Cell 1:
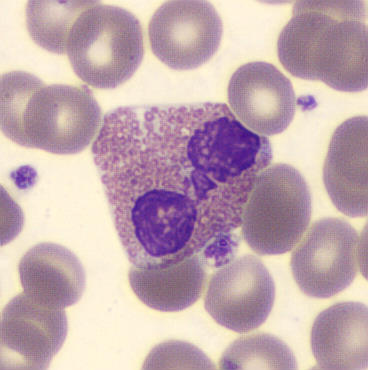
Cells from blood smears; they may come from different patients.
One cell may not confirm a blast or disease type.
Eosinophil.
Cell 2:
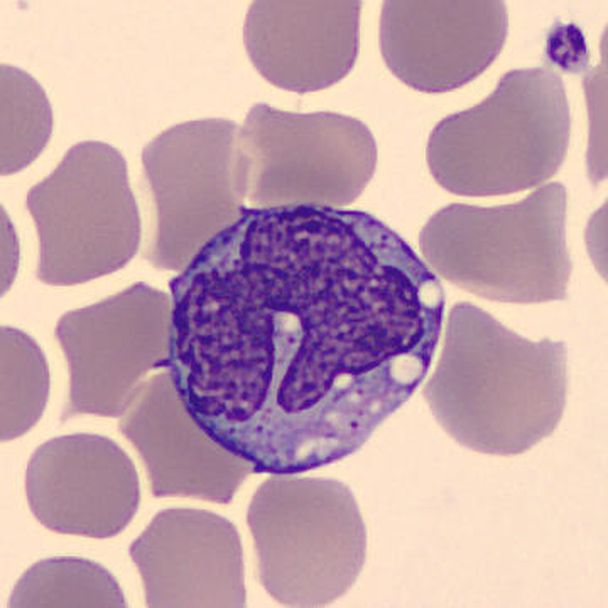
Monocyte.
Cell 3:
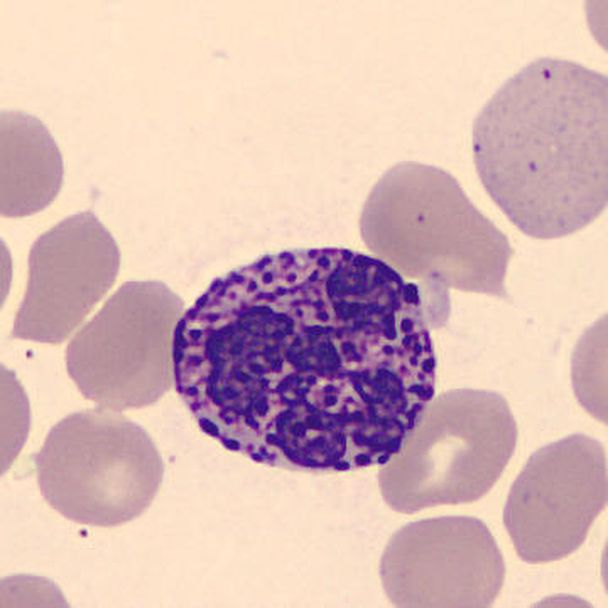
Basophil.
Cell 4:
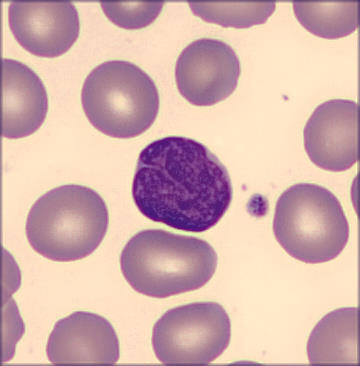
Follicular lymphoma cell.